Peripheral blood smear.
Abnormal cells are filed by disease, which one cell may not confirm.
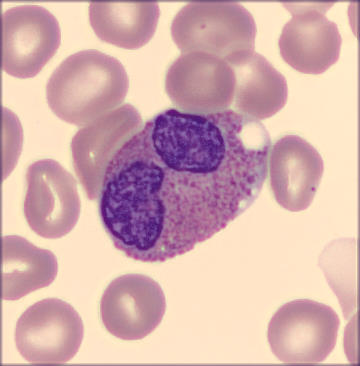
This is an eosinophil.